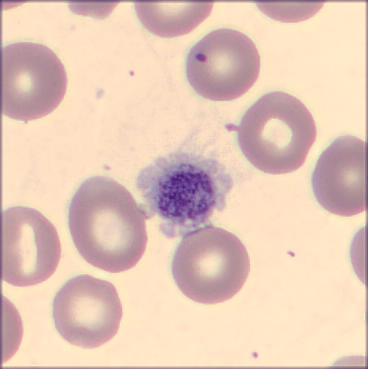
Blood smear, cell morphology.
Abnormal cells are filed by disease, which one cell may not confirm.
Classified as a giant platelet.